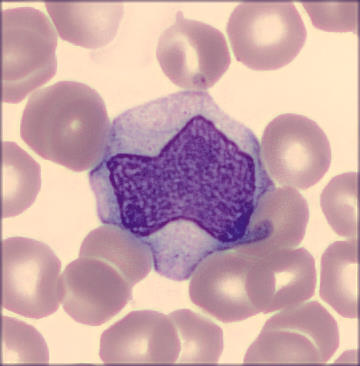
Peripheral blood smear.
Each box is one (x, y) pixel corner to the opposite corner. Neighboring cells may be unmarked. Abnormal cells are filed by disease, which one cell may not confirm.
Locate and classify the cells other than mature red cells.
Monocyte: (89, 88) to (268, 283)